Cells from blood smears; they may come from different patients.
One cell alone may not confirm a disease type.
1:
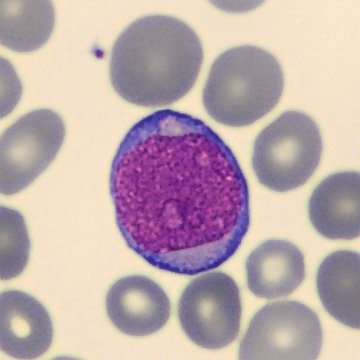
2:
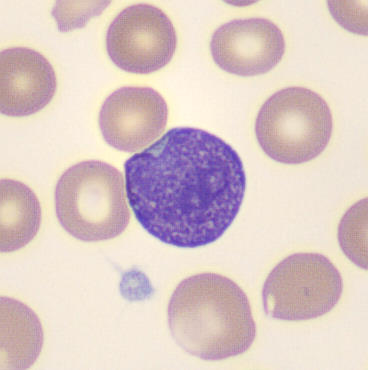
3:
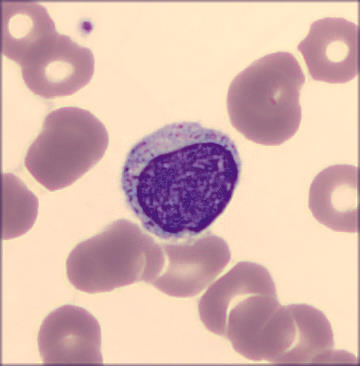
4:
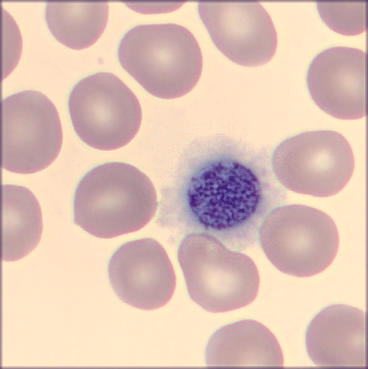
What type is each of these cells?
1: undifferentiated blast
2: undifferentiated blast
3: large granular lymphocyte
4: giant platelet